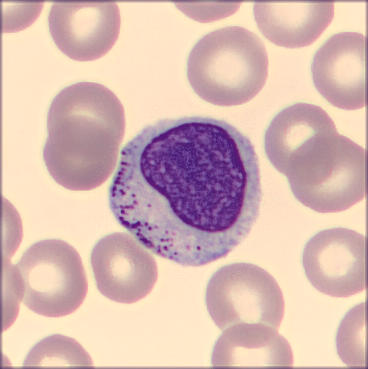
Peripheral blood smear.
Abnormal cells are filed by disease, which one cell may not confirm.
The cell is a large granular lymphocyte.